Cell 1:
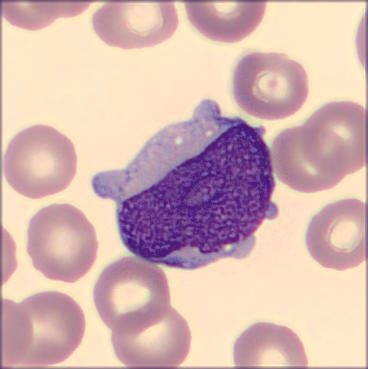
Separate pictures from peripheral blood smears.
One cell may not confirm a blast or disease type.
Myeloblast.
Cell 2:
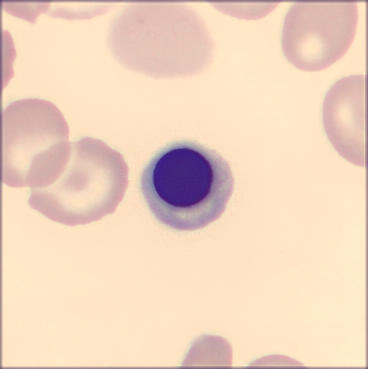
Erythroblast.